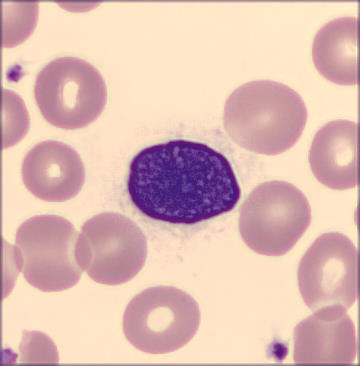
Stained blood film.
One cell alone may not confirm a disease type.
Classified as a lysed cell.